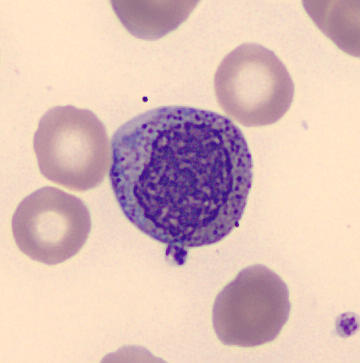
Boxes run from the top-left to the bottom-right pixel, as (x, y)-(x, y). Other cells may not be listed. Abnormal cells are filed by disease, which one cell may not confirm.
Peripheral blood smear.
(107, 101)-(254, 252): monocyte